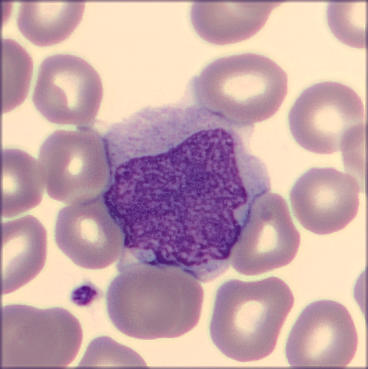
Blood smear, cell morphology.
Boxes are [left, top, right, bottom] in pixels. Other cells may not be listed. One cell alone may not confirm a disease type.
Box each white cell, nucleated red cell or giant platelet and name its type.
Monocyte: [99, 103, 266, 280]